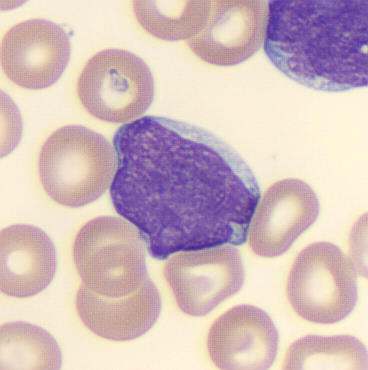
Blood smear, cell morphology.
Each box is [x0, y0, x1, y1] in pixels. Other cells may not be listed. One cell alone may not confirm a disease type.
[102, 111, 262, 264]: lymphoblast
[241, 0, 364, 130]: lymphoblast